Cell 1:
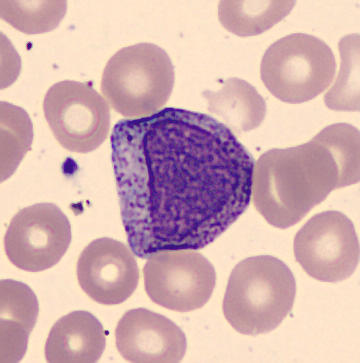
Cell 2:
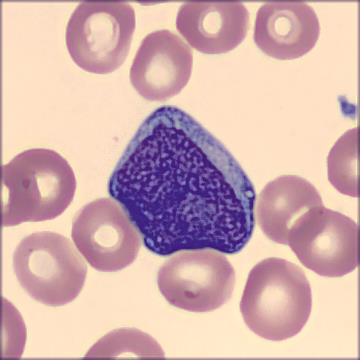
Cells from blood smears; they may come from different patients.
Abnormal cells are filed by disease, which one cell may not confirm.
Cell 1: myelocyte
Cell 2: undifferentiated blast